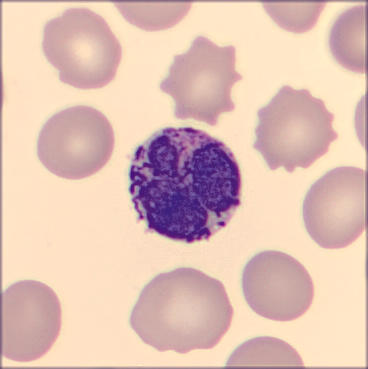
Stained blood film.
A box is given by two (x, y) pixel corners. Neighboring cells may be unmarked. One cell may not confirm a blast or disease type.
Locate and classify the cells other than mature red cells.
Basophil: (127, 123)-(243, 243)